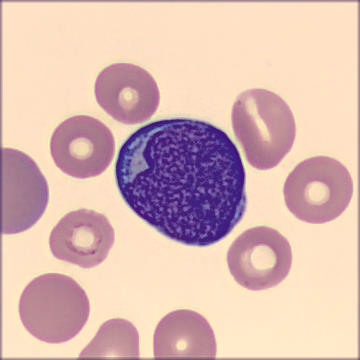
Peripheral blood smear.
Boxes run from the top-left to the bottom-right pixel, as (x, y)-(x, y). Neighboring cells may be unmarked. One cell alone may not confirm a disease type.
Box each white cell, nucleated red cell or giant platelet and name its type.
Lymphoblast: (114, 114)-(249, 249)